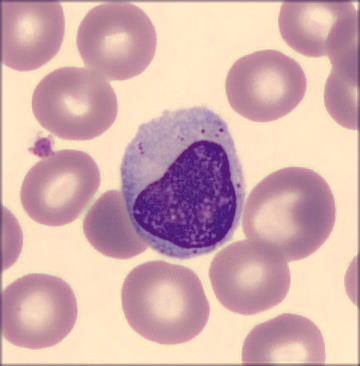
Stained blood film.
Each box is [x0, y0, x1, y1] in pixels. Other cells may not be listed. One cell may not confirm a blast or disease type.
[117, 104, 246, 258]: large granular lymphocyte